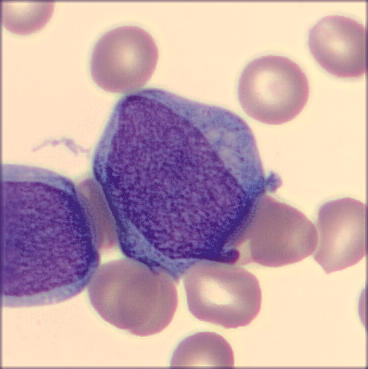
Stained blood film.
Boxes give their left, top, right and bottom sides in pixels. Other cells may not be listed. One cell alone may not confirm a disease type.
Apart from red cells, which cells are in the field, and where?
Undifferentiated blast: left=3, top=150, right=85, bottom=314
Monoblast: left=91, top=86, right=264, bottom=281